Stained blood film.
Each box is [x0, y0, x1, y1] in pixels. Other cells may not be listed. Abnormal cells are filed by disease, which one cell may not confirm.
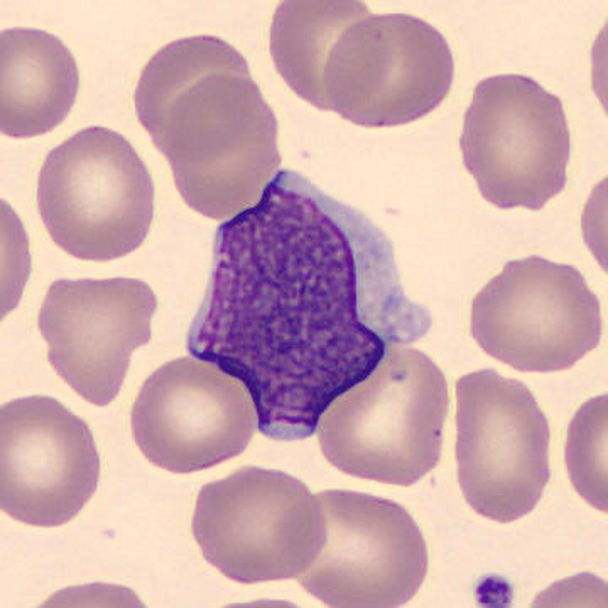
Myeloblast: [186, 165, 411, 445]